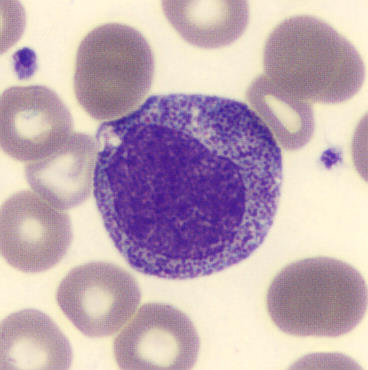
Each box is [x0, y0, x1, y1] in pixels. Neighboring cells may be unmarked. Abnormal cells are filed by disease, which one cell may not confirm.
Peripheral blood smear.
Promyelocyte: [88, 87, 285, 282]